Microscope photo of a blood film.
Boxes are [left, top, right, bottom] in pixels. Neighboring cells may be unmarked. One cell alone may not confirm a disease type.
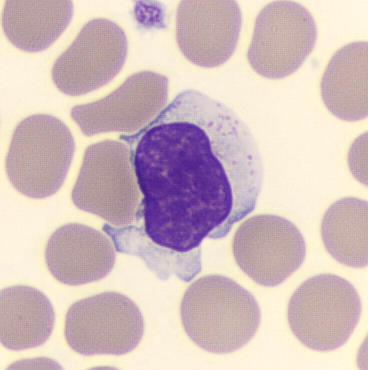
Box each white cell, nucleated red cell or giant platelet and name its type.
Large granular lymphocyte: [125, 88, 264, 283]